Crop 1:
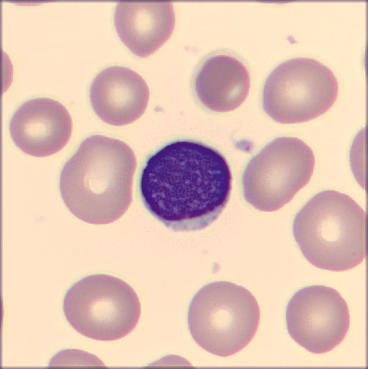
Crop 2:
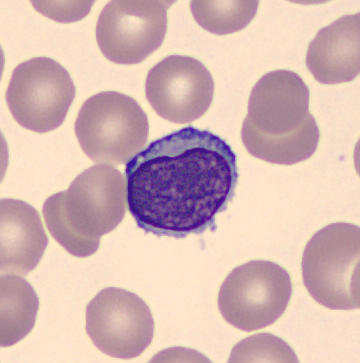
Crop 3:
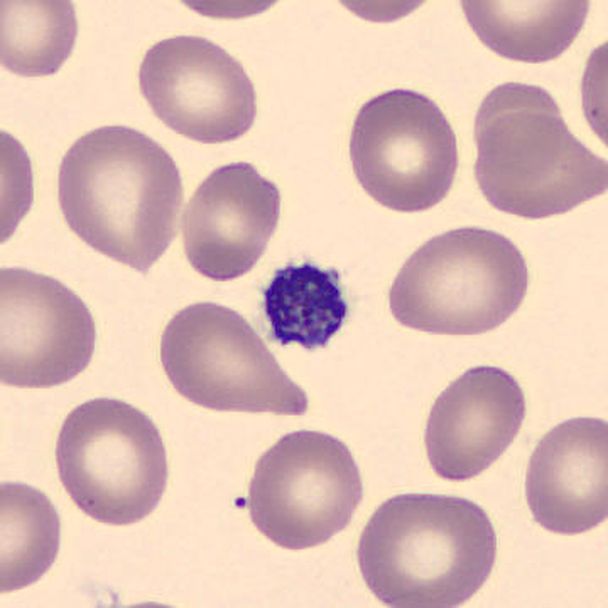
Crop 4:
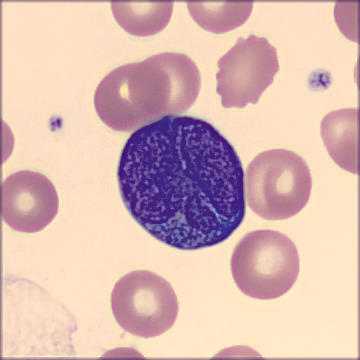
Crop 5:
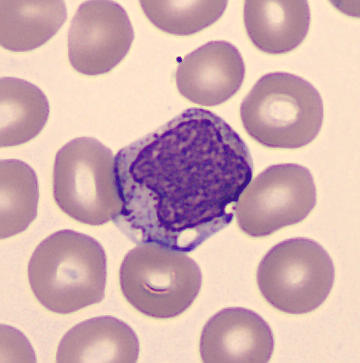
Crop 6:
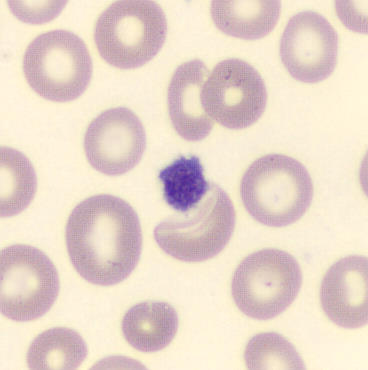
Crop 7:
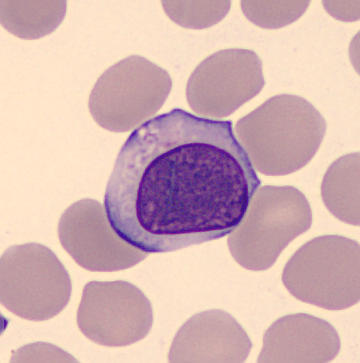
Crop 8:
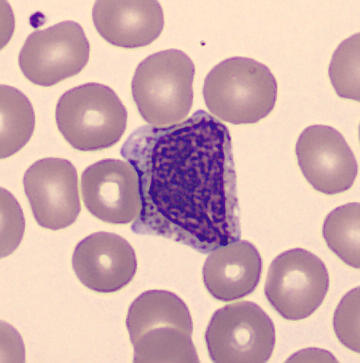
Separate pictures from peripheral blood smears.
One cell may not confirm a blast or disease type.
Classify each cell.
Crop 1: lymphocyte
Crop 2: lymphocyte
Crop 3: giant platelet
Crop 4: acute promyelocytic leukemia (AML-M3) cell
Crop 5: myelocyte
Crop 6: giant platelet
Crop 7: hyperbasophilic/activated lymphocyte
Crop 8: myelocyte